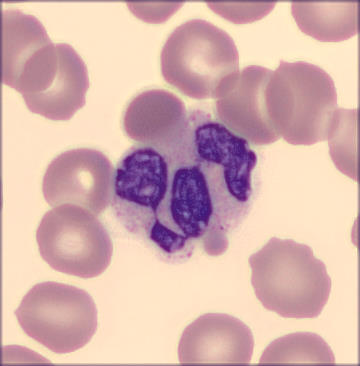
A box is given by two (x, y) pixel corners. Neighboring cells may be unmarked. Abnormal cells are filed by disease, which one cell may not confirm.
Blood smear, cell morphology.
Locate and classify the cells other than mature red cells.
Neutrophil: (110, 108)-(259, 264)